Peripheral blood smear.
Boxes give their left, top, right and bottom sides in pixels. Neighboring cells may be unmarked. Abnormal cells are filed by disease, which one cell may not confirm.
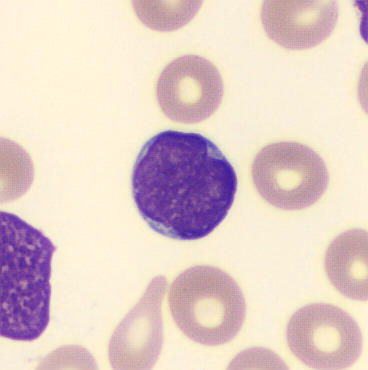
Mantle cell lymphoma cell: left=128, top=128, right=240, bottom=242